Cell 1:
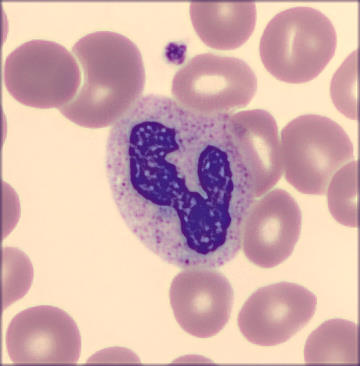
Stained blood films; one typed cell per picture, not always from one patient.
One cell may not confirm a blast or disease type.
Neutrophil.
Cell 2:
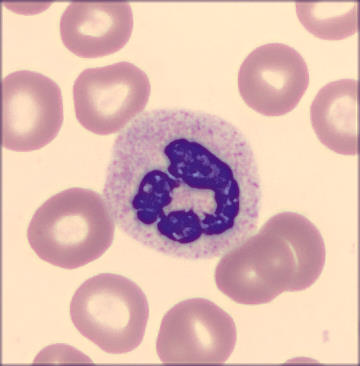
Neutrophil.
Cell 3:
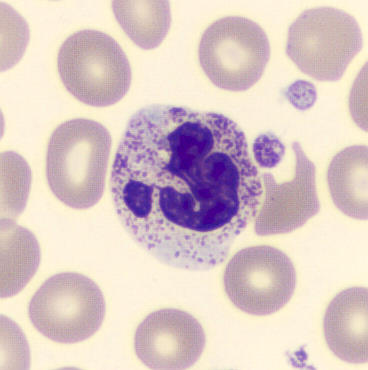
Neutrophil.
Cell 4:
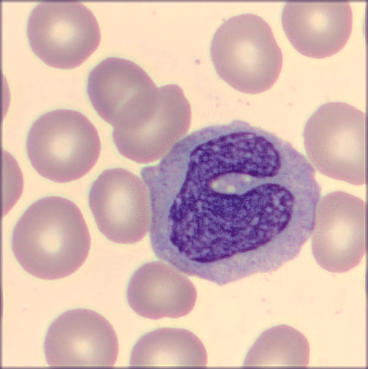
Monocyte.